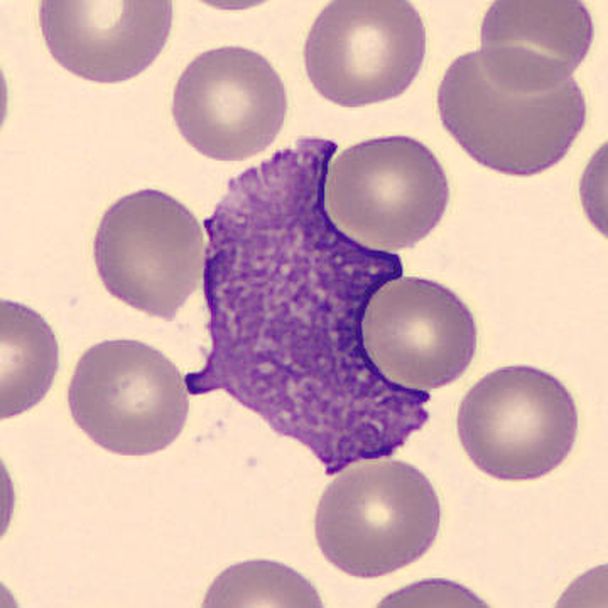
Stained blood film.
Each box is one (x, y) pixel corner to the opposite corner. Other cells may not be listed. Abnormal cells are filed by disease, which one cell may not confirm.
Lysed cell: (195, 135) to (427, 477)